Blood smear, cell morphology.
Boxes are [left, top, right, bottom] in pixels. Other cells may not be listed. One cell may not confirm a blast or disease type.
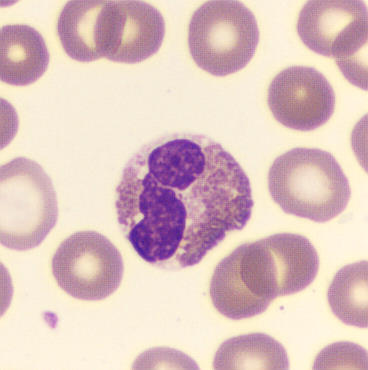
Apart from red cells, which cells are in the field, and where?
Eosinophil: [112, 128, 253, 272]